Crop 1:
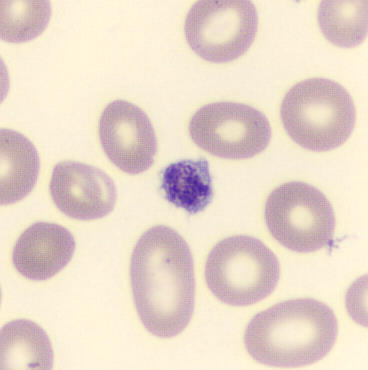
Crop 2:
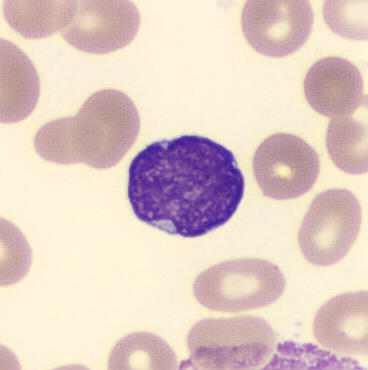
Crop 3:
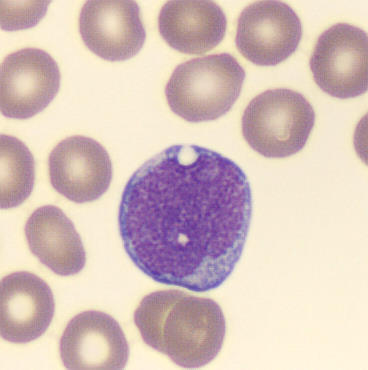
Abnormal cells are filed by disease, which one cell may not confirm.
Separate pictures from peripheral blood smears.
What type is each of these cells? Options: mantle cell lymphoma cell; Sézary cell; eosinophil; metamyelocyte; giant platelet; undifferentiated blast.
Crop 1: giant platelet
Crop 2: mantle cell lymphoma cell
Crop 3: undifferentiated blast